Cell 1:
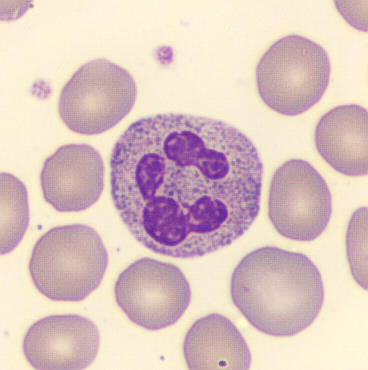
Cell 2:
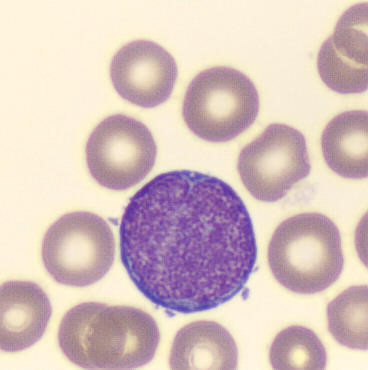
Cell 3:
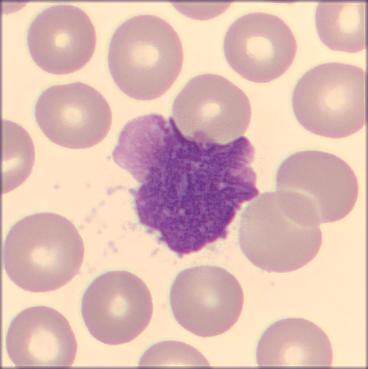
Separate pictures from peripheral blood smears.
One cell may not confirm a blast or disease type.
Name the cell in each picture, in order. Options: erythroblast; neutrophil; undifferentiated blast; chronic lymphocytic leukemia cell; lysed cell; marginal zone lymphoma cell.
Cell 1: neutrophil
Cell 2: undifferentiated blast
Cell 3: lysed cell